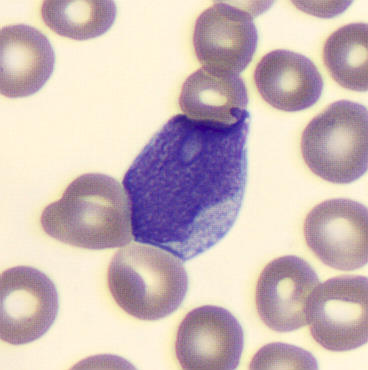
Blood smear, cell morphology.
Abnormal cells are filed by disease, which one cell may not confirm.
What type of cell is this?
Myeloblast.